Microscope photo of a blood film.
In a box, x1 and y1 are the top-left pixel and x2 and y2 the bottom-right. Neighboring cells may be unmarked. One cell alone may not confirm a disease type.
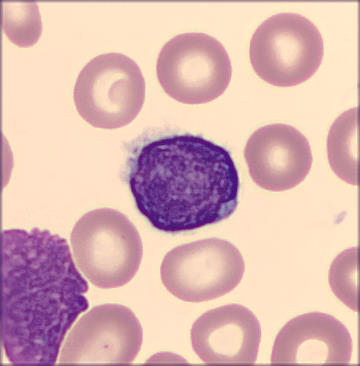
Chronic lymphocytic leukemia cell: x1=0 y1=224 x2=110 y2=366
Chronic lymphocytic leukemia cell: x1=123 y1=129 x2=240 y2=234